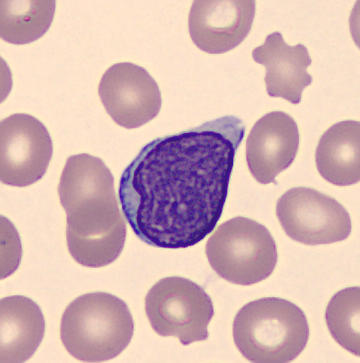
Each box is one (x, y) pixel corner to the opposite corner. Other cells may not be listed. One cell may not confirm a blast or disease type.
Peripheral blood smear.
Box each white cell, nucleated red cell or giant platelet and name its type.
Lymphoblast: (117, 117) to (241, 251)